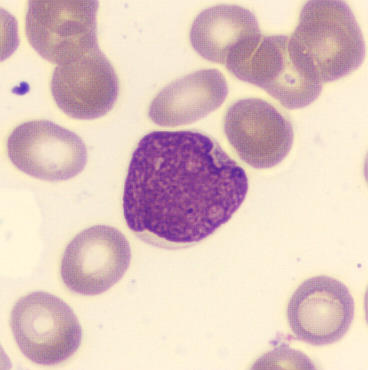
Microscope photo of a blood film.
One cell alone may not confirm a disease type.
This is a lymphoblast.